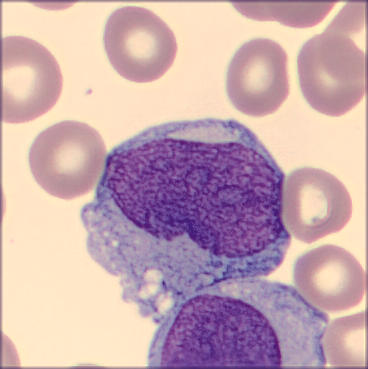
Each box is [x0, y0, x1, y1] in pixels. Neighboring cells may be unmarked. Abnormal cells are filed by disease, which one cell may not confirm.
Microscope photo of a blood film.
[83, 117, 289, 334]: monoblast
[132, 275, 343, 369]: monoblast